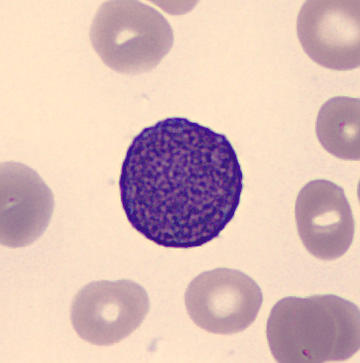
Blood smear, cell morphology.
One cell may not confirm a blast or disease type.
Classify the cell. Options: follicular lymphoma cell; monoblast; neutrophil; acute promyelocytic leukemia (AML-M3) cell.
Acute promyelocytic leukemia (AML-M3) cell.